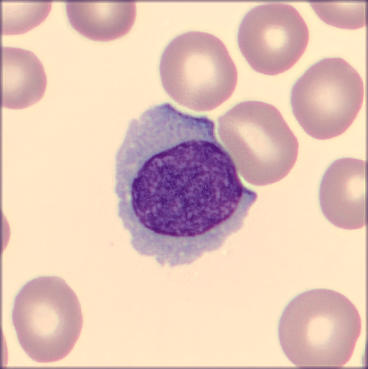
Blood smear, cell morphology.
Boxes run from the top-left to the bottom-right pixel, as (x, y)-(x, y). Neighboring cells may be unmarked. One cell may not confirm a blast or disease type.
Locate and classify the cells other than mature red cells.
Hyperbasophilic/activated lymphocyte: (112, 101)-(249, 268)